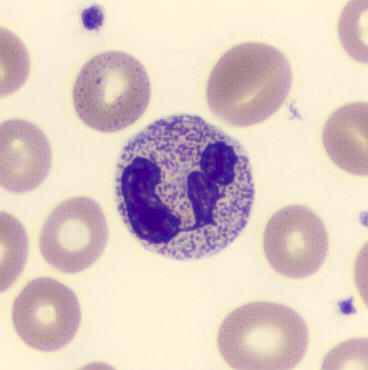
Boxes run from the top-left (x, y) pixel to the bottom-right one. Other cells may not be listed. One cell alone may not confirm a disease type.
Peripheral blood smear.
Neutrophil: (113, 111) to (259, 264)